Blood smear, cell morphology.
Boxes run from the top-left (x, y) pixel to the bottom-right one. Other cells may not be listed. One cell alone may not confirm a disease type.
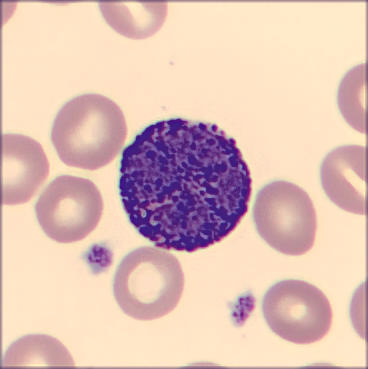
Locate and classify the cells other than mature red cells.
Basophil: (116, 112) to (252, 255)